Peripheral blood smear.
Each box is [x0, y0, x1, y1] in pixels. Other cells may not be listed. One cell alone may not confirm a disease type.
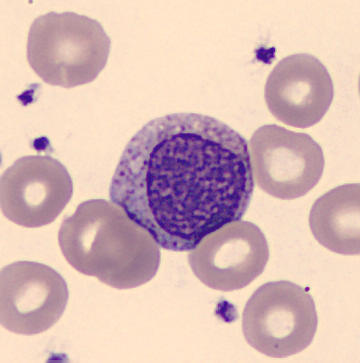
[108, 110, 255, 253]: myelocyte